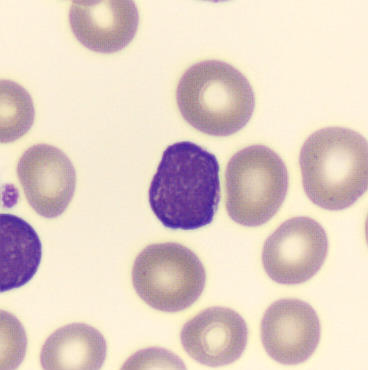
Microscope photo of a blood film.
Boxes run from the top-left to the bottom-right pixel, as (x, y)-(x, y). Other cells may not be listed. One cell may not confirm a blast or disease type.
Follicular lymphoma cell: (147, 138)-(224, 231)